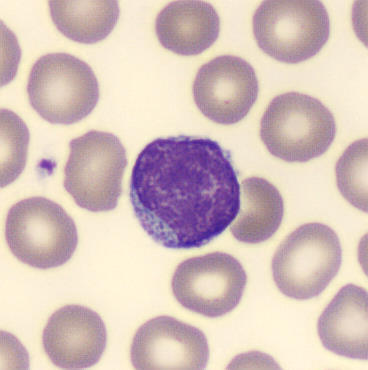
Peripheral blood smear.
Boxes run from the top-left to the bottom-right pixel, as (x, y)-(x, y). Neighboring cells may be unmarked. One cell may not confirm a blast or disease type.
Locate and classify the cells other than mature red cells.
Large granular lymphocyte: (127, 131)-(241, 251)